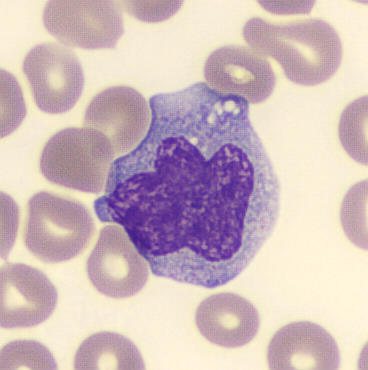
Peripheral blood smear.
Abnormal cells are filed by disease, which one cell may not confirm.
This is a monocyte.